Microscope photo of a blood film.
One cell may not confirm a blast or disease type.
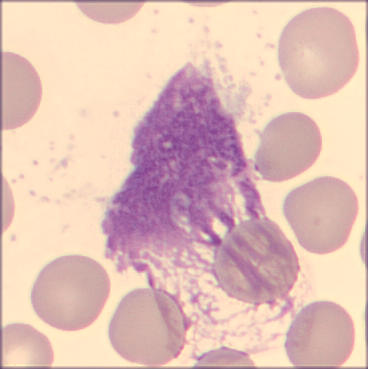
This is a lysed cell.